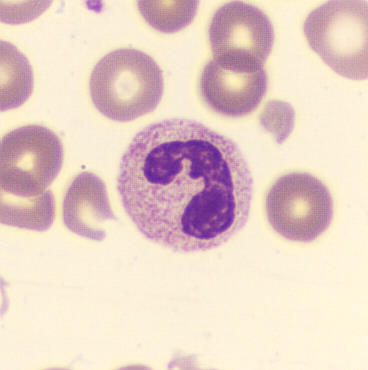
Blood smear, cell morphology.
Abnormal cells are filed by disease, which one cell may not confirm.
Neutrophil.